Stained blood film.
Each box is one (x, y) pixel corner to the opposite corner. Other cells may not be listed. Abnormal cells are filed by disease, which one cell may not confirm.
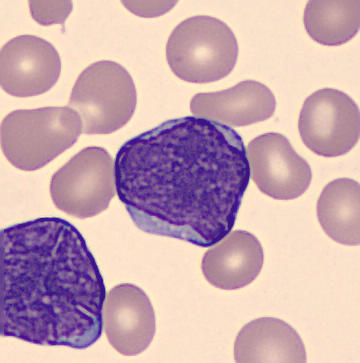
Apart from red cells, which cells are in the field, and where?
Lymphoblast: (0, 213) to (107, 349)
Lymphoblast: (112, 114) to (251, 249)